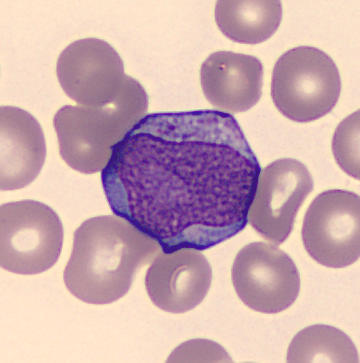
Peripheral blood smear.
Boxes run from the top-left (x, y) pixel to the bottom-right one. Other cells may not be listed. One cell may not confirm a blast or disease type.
(101, 105) to (262, 253): lymphoblast